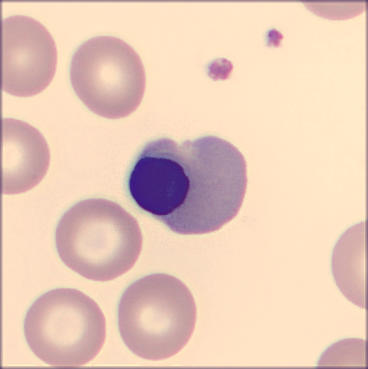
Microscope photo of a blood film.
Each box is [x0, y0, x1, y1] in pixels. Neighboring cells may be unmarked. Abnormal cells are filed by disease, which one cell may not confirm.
[127, 134, 247, 235]: erythroblast